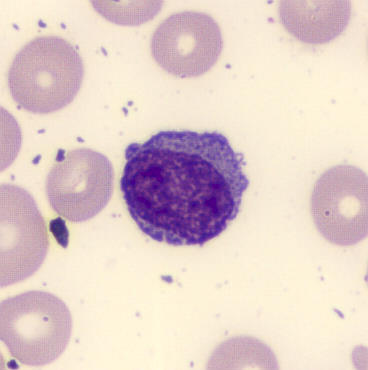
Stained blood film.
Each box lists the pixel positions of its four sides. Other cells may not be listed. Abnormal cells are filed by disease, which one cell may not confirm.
Lymphoblast: left=119, top=125, right=250, bottom=250